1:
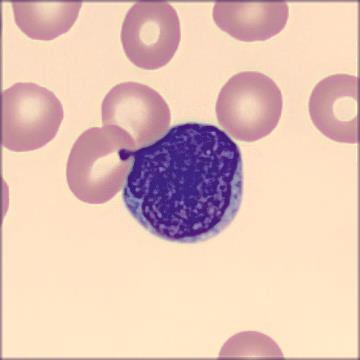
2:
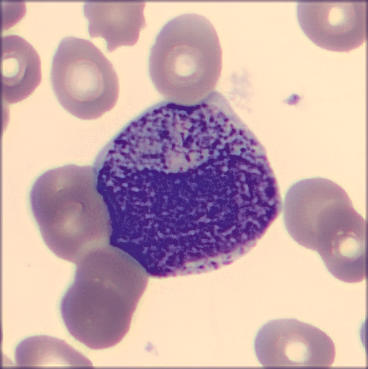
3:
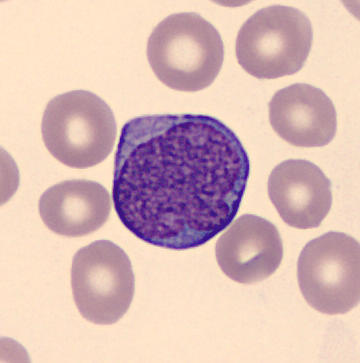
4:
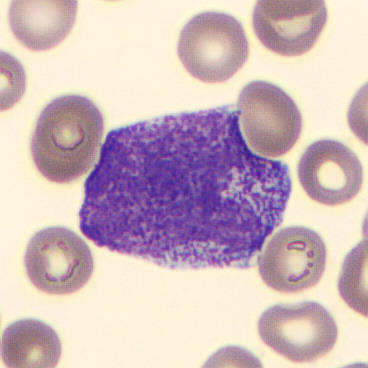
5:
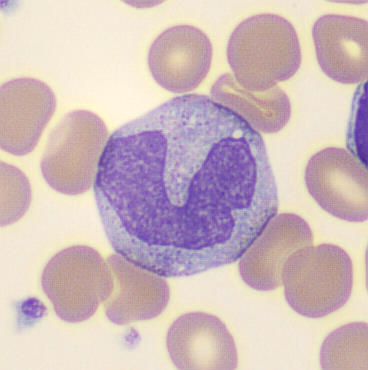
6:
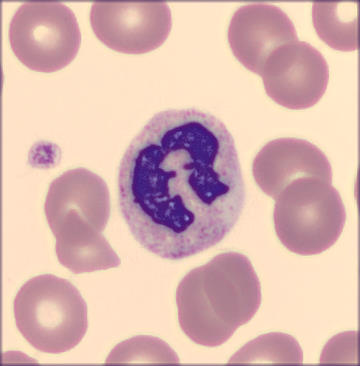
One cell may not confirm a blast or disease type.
Cells from blood smears; they may come from different patients.
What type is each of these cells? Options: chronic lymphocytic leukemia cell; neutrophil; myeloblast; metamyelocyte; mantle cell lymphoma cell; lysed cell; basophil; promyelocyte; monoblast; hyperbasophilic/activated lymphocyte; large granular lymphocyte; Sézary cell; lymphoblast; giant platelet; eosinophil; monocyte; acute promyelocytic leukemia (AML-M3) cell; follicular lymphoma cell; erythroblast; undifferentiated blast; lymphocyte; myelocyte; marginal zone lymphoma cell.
1: undifferentiated blast
2: promyelocyte
3: lymphoblast
4: promyelocyte
5: monocyte
6: neutrophil